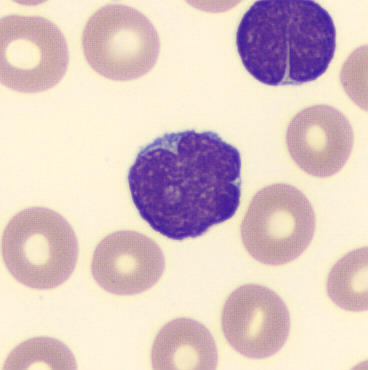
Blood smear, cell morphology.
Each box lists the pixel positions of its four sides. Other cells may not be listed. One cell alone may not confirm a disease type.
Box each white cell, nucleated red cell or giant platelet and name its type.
Mantle cell lymphoma cell: left=126, top=126, right=245, bottom=241
Mantle cell lymphoma cell: left=232, top=0, right=342, bottom=89